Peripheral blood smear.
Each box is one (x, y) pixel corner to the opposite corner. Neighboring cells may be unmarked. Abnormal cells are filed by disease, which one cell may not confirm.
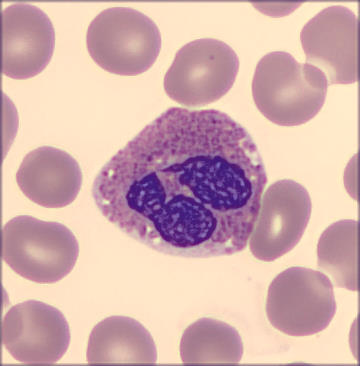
Eosinophil: (93, 103) to (266, 259)